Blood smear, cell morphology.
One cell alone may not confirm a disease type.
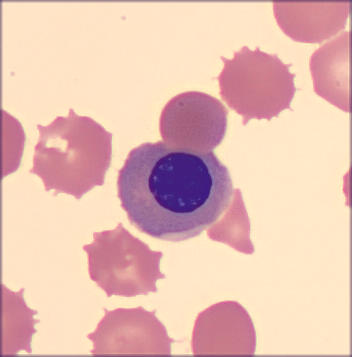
The cell is an erythroblast.